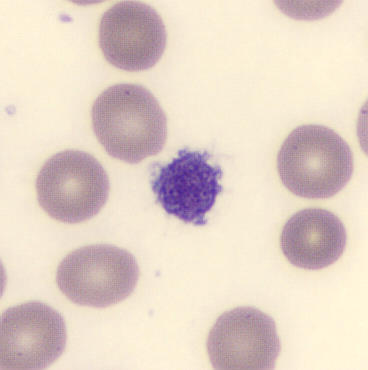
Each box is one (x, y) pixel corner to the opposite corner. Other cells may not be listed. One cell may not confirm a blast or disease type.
Peripheral blood smear.
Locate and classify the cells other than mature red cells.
Giant platelet: (148, 146) to (226, 227)